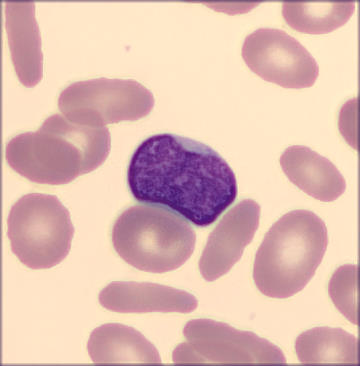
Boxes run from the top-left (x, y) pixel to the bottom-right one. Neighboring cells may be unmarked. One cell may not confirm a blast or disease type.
Stained blood film.
(125, 132) to (237, 227): lymphoblast